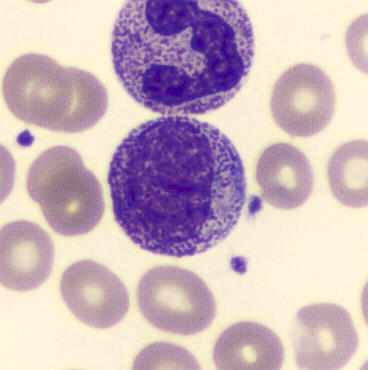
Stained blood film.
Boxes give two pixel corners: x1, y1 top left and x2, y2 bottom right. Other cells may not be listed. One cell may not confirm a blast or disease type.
Myelocyte: x1=93 y1=109 x2=250 y2=278
Neutrophil: x1=108 y1=0 x2=261 y2=115